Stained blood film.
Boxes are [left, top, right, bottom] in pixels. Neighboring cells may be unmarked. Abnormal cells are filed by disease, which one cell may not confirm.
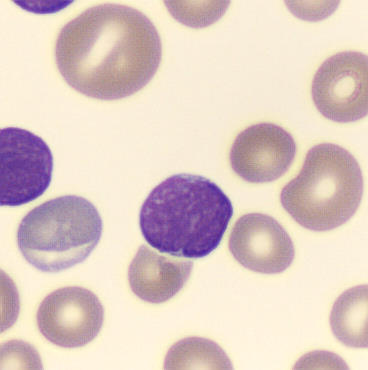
Follicular lymphoma cell: [136, 171, 234, 259]